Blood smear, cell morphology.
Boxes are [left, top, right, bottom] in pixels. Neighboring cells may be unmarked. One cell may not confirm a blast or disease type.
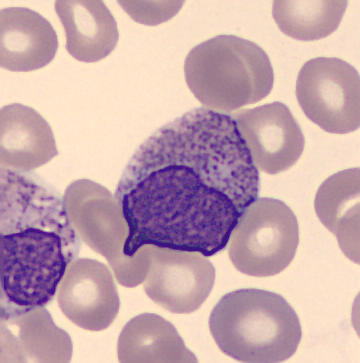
[113, 107, 260, 261]: myelocyte